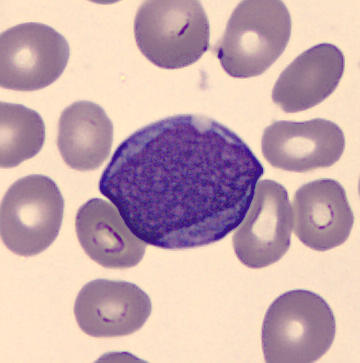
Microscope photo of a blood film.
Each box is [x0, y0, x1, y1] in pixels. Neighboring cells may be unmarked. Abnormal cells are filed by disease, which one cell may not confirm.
Myeloblast: [98, 113, 263, 252]